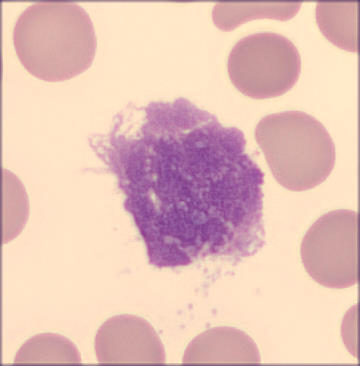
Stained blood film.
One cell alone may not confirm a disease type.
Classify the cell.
Lysed cell.